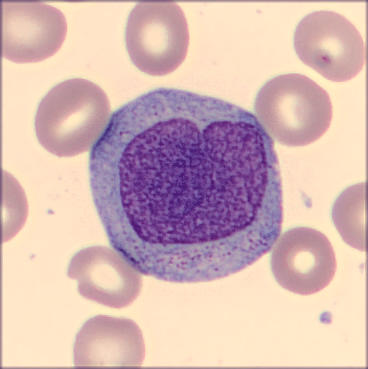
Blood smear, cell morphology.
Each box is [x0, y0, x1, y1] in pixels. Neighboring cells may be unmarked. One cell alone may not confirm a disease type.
Monoblast: [87, 84, 285, 287]